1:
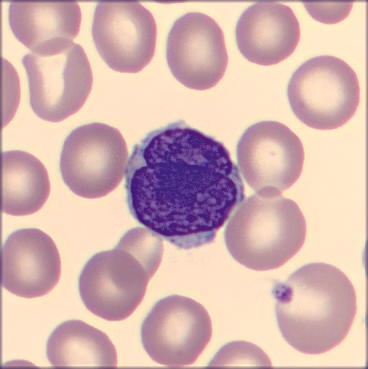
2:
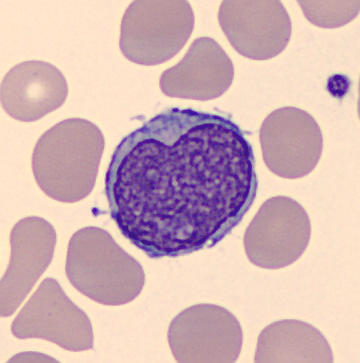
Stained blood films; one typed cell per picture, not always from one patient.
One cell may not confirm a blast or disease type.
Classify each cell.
1: Sézary cell
2: mantle cell lymphoma cell